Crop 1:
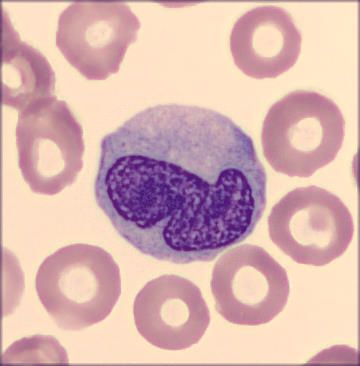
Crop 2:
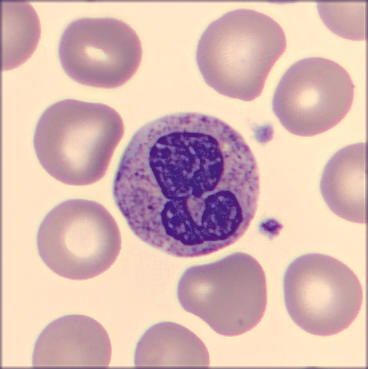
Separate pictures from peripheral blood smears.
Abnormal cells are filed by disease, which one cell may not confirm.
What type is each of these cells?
Crop 1: monocyte
Crop 2: neutrophil